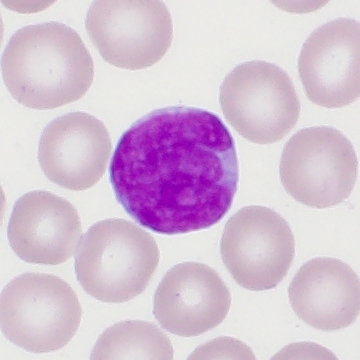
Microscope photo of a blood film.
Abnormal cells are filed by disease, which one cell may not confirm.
Follicular lymphoma cell.